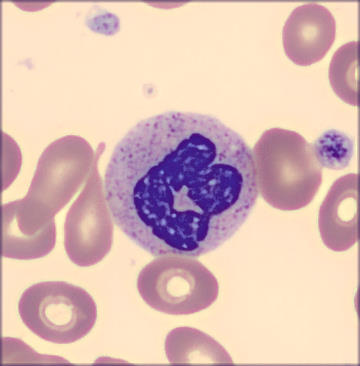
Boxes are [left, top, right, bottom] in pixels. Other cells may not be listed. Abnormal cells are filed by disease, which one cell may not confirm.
Microscope photo of a blood film.
Neutrophil: [102, 110, 260, 259]